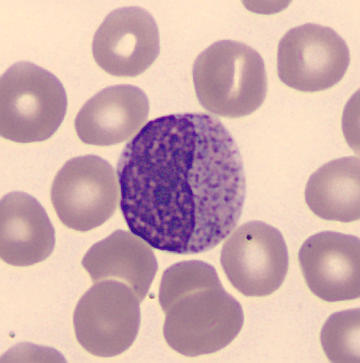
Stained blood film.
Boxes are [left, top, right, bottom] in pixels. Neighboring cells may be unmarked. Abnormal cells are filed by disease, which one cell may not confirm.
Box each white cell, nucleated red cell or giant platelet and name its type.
Metamyelocyte: [115, 111, 248, 256]